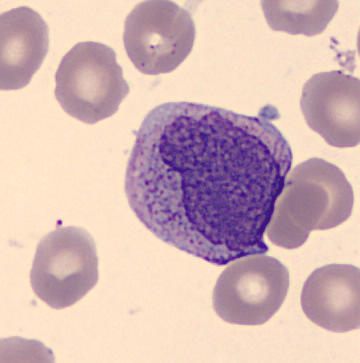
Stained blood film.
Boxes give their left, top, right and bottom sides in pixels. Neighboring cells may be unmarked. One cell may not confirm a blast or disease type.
Acute promyelocytic leukemia (AML-M3) cell: left=122, top=98, right=292, bottom=267